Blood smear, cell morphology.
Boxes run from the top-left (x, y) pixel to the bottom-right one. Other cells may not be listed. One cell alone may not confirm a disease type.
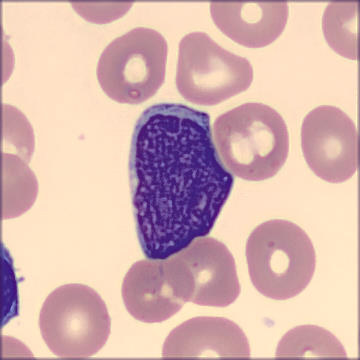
Undifferentiated blast: (125, 102) to (235, 259)